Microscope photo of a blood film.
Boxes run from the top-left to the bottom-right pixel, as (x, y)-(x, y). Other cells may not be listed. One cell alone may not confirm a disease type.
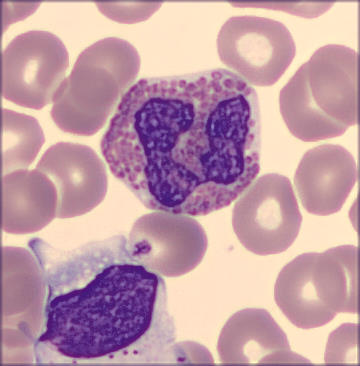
(30, 234)-(174, 366): eosinophil
(100, 66)-(263, 217): eosinophil